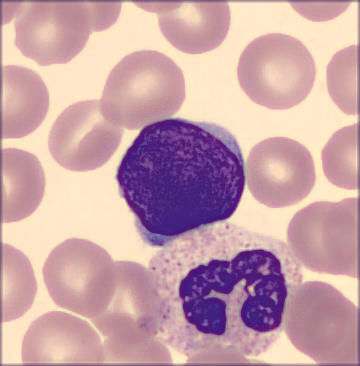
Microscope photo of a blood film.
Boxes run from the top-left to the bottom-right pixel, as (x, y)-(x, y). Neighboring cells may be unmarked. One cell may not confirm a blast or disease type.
Sézary cell: (116, 116)-(245, 246)
Neutrophil: (147, 220)-(306, 350)